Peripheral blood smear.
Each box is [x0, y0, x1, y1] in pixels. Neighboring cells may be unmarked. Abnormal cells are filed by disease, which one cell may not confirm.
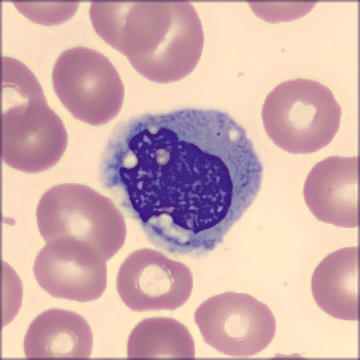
Monocyte: [99, 105, 263, 258]